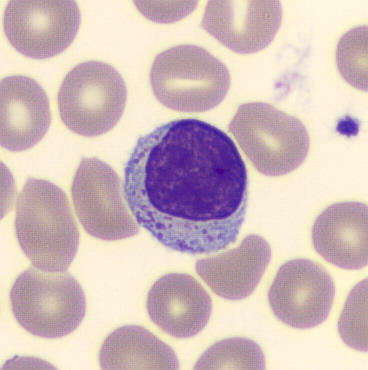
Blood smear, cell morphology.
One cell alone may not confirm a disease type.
Cell type: large granular lymphocyte.